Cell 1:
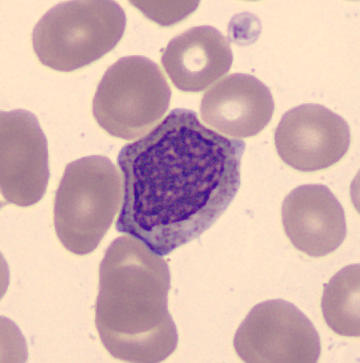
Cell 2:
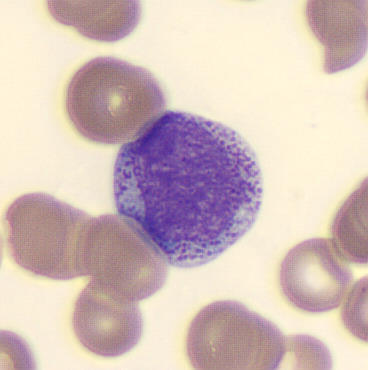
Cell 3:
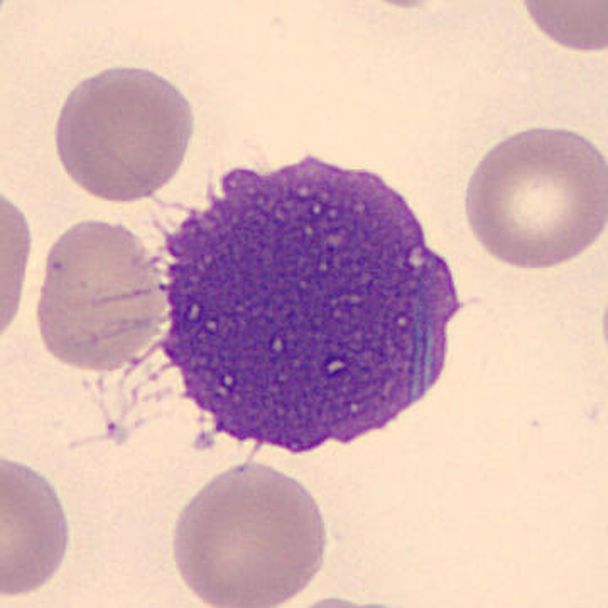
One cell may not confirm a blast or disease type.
Separate pictures from peripheral blood smears.
Cell 1: myelocyte
Cell 2: promyelocyte
Cell 3: lysed cell